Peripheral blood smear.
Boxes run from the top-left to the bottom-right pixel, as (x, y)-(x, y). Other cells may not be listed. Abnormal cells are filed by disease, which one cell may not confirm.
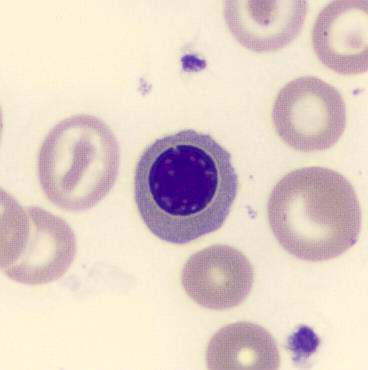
(133, 125)-(239, 245): erythroblast